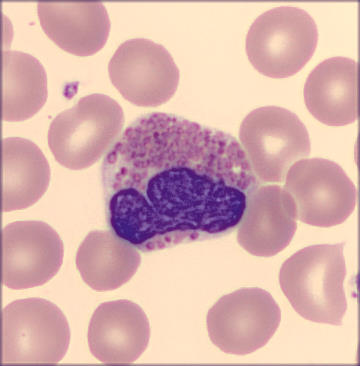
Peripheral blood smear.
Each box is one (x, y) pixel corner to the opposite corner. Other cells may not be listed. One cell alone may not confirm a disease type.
Eosinophil: (98, 108) to (251, 254)